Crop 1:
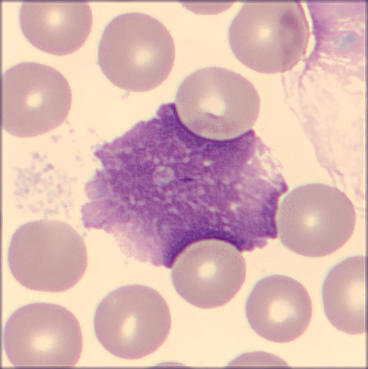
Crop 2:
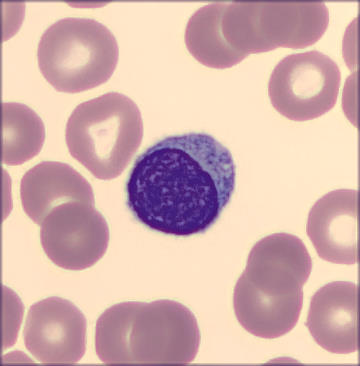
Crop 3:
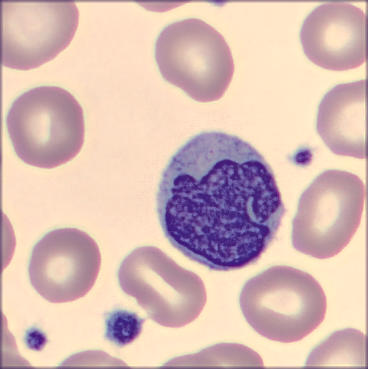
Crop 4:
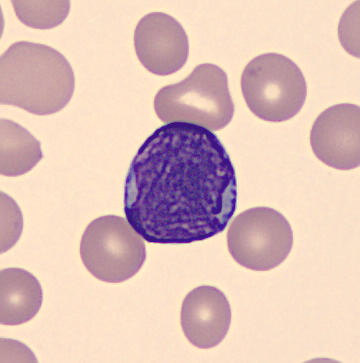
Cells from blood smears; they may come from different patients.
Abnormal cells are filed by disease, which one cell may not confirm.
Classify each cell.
Crop 1: lysed cell
Crop 2: lymphocyte
Crop 3: monocyte
Crop 4: lymphoblast